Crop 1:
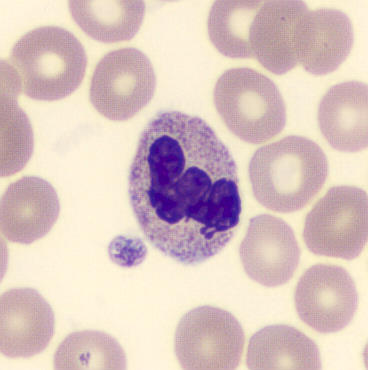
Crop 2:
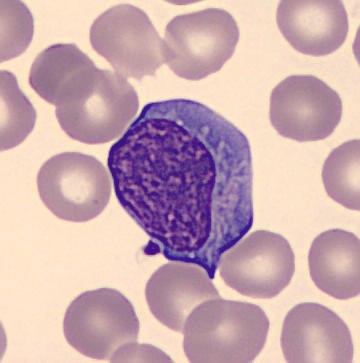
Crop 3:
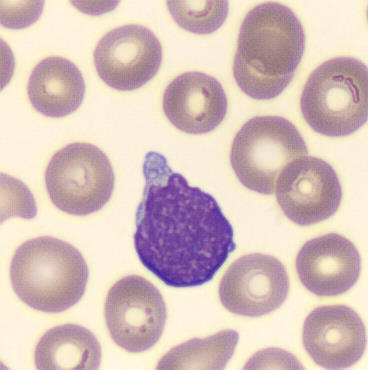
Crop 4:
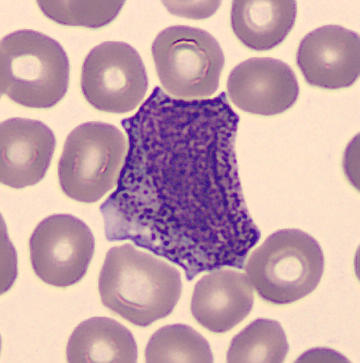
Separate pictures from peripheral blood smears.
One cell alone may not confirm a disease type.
Crop 1: neutrophil
Crop 2: hyperbasophilic/activated lymphocyte
Crop 3: lymphoblast
Crop 4: promyelocyte